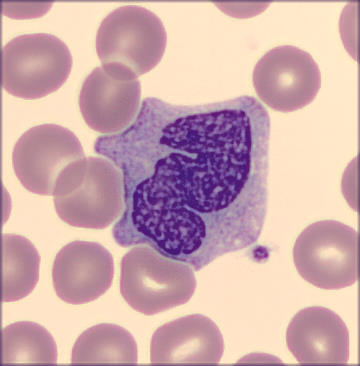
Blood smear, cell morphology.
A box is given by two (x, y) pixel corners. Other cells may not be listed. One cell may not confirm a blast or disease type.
Monocyte: (95, 95)-(272, 271)